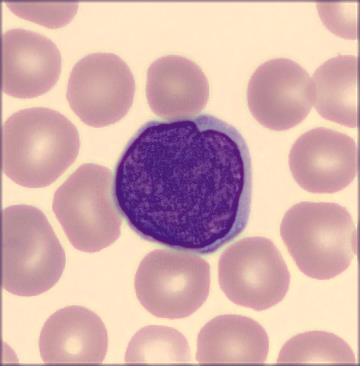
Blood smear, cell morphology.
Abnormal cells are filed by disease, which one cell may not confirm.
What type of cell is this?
Sézary cell.